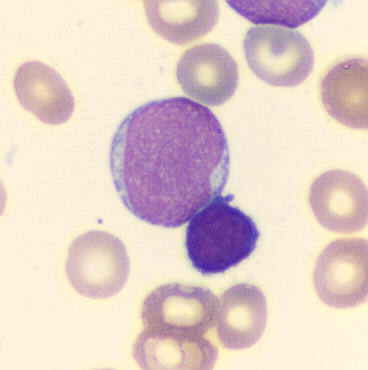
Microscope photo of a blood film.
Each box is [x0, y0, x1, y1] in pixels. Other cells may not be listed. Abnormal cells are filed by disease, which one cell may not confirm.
Lymphoblast: [106, 95, 232, 228]